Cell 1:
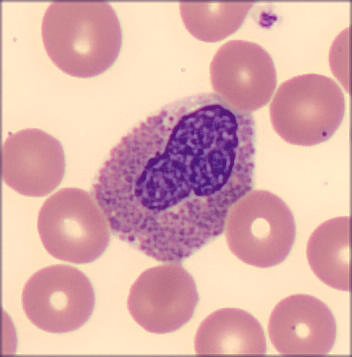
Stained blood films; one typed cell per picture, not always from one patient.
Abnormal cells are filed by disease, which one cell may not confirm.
Eosinophil.
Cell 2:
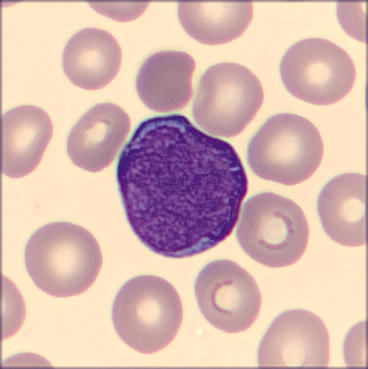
Lymphoblast.
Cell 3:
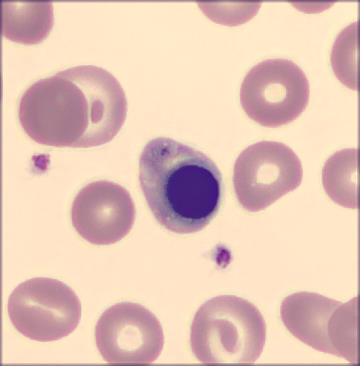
Erythroblast.
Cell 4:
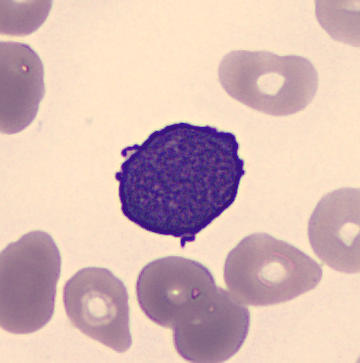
Acute promyelocytic leukemia (AML-M3) cell.
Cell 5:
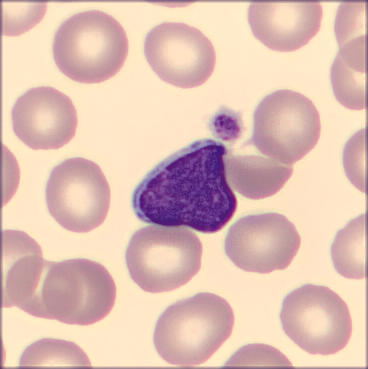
Lymphocyte.
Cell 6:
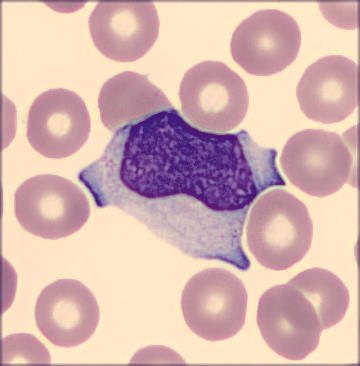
Hyperbasophilic/activated lymphocyte.